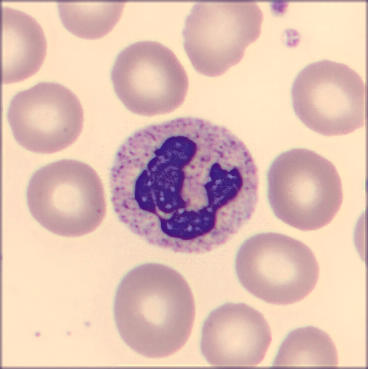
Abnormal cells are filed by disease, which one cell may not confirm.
Peripheral blood smear.
Classified as a neutrophil.